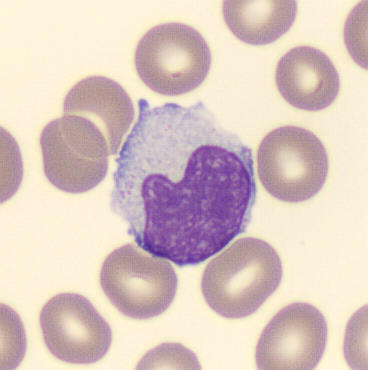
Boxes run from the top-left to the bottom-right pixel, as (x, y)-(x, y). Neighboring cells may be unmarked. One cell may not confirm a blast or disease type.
Blood smear, cell morphology.
(108, 98)-(258, 267): large granular lymphocyte